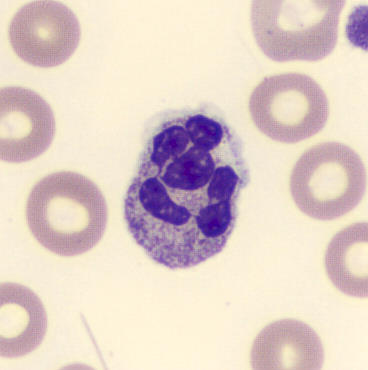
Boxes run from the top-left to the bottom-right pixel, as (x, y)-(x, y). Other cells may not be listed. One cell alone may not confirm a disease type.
Blood smear, cell morphology.
Neutrophil: (122, 107)-(252, 271)